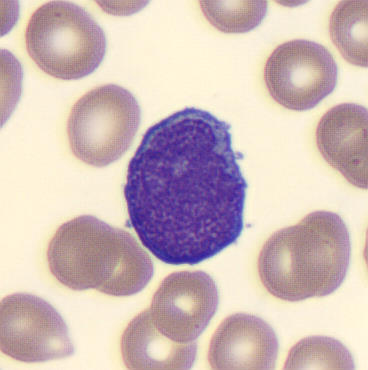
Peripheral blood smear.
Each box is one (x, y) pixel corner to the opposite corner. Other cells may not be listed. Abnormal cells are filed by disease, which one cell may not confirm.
Myeloblast: (122, 105) to (252, 267)